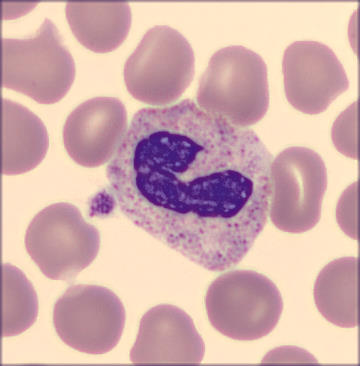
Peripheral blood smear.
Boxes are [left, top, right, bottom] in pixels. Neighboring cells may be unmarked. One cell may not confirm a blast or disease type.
Neutrophil: [105, 99, 274, 273]